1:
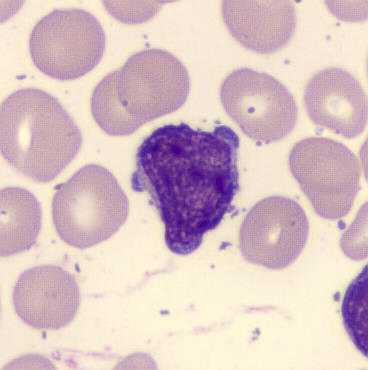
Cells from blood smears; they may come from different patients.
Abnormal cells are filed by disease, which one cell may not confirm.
Lymphoblast.
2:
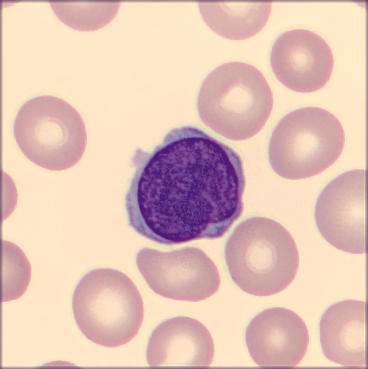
Sézary cell.
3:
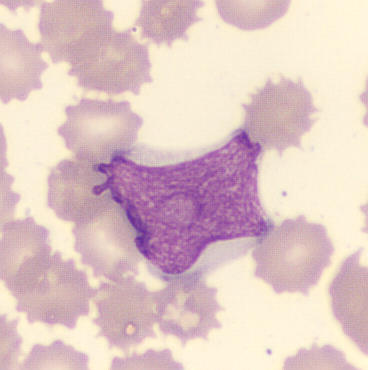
Undifferentiated blast.
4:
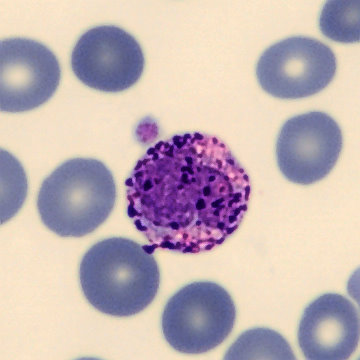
Basophil.